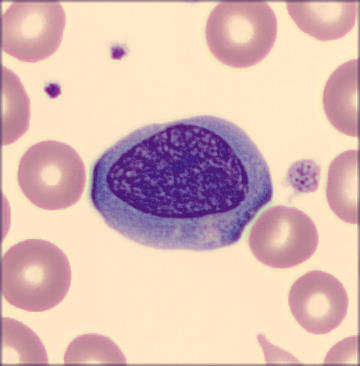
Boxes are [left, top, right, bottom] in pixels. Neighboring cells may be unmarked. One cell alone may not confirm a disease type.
Microscope photo of a blood film.
[86, 113, 273, 255]: hyperbasophilic/activated lymphocyte